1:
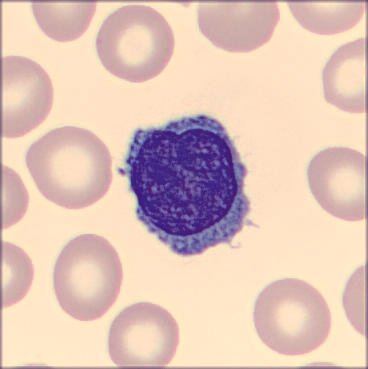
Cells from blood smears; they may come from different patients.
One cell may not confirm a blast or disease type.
Lymphocyte.
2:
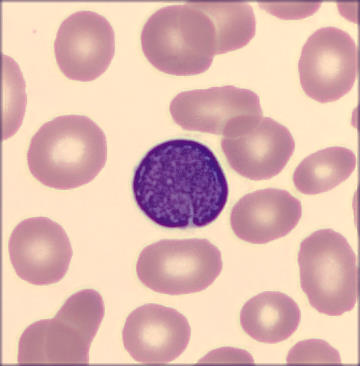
Lymphoblast.
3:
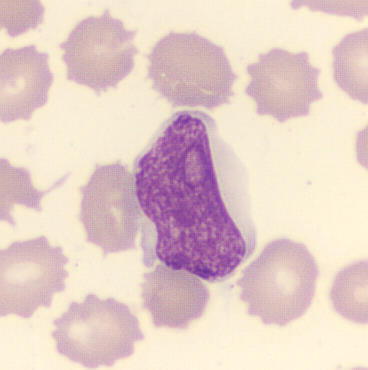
Undifferentiated blast.
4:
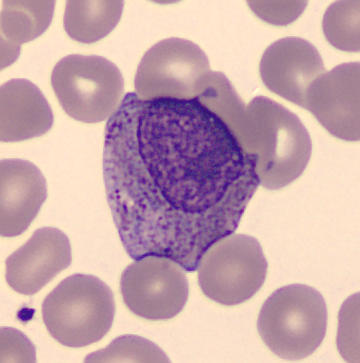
Promyelocyte.